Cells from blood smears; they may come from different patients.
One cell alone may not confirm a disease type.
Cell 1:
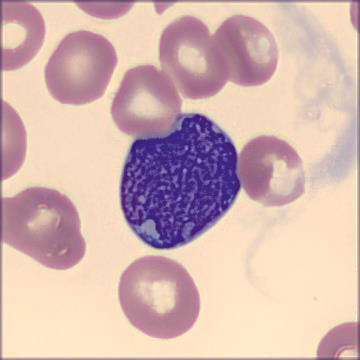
Undifferentiated blast.
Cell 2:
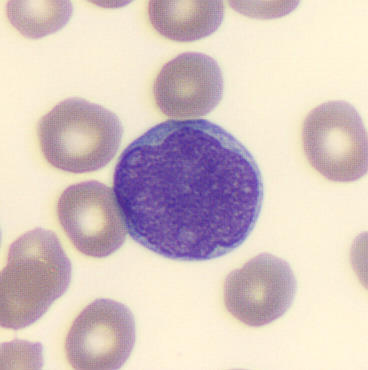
Myeloblast.
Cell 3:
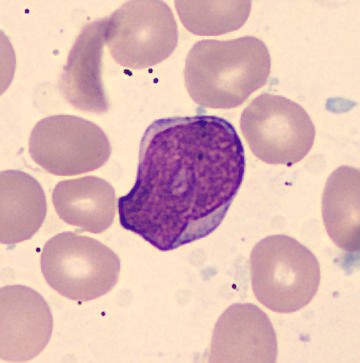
Undifferentiated blast.
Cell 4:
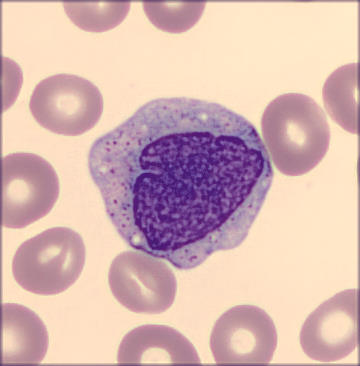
Monocyte.
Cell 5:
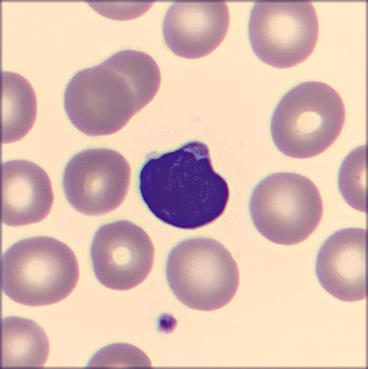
Lymphoblast.
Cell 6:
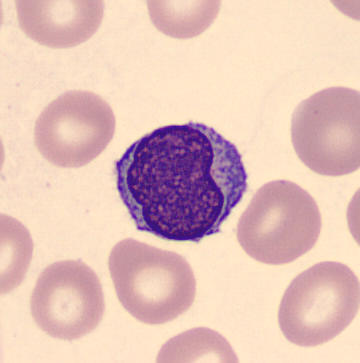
Marginal zone lymphoma cell.